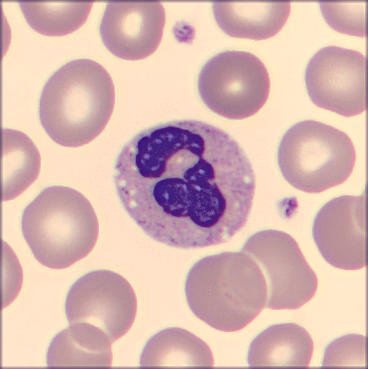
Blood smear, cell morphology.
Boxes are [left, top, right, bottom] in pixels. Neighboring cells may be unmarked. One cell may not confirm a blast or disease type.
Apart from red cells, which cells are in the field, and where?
Neutrophil: [113, 116, 255, 253]